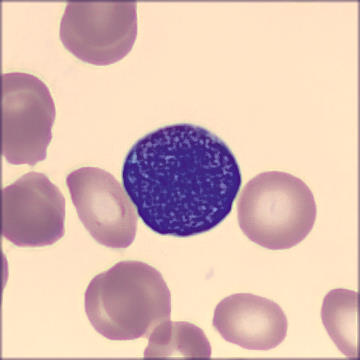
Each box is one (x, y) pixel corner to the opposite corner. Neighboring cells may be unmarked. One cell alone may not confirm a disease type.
Stained blood film.
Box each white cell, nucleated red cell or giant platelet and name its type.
Undifferentiated blast: (120, 120) to (243, 238)